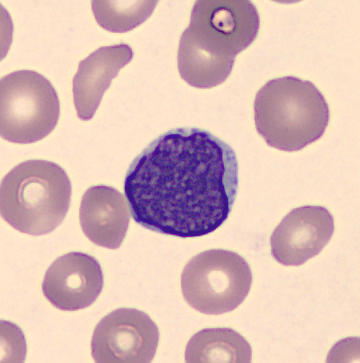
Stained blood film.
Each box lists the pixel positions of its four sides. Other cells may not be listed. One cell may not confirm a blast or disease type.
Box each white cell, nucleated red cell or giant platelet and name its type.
Lymphoblast: left=122, top=124, right=240, bottom=239